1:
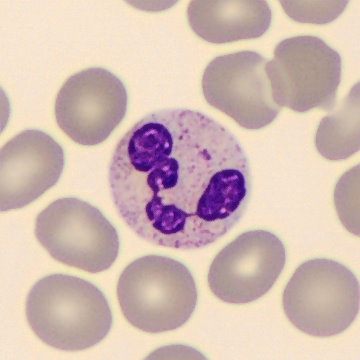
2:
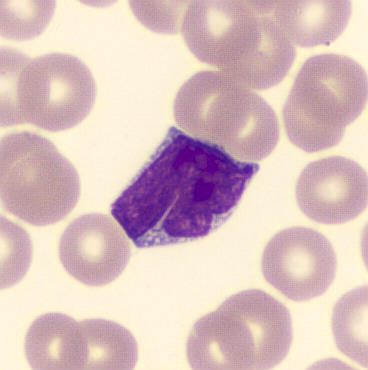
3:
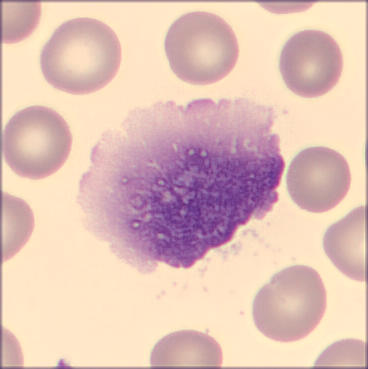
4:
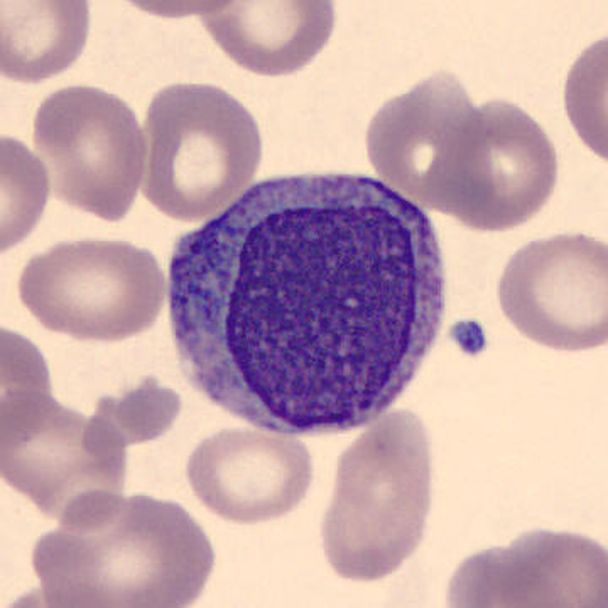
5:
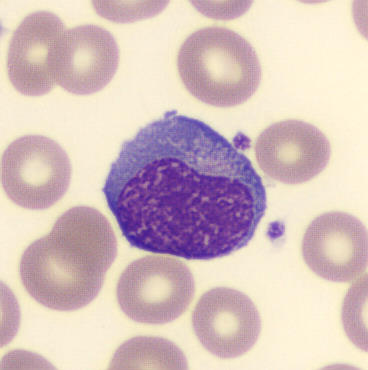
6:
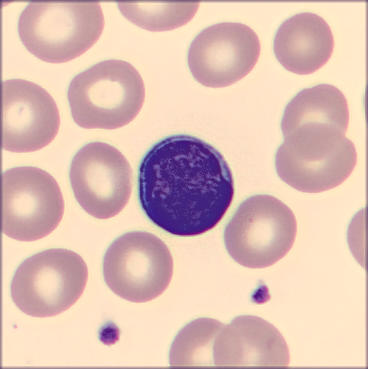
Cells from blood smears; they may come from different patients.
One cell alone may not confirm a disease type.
1: neutrophil
2: follicular lymphoma cell
3: lysed cell
4: monocyte
5: hyperbasophilic/activated lymphocyte
6: chronic lymphocytic leukemia cell